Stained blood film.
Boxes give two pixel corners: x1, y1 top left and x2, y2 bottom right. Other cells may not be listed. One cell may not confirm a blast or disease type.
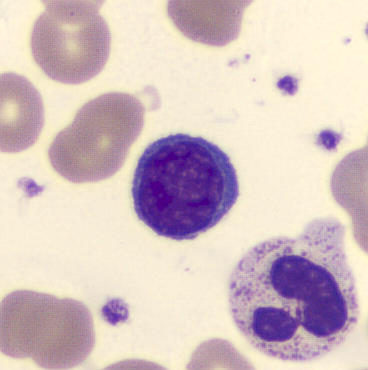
x1=129 y1=130 x2=241 y2=242: lymphocyte
x1=227 y1=223 x2=361 y2=366: neutrophil